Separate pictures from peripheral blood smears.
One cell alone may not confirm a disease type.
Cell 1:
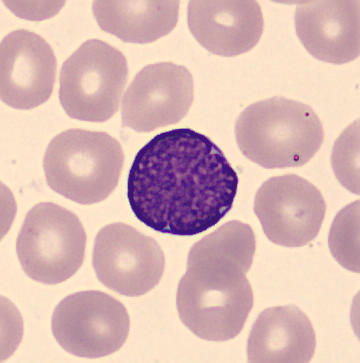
Follicular lymphoma cell.
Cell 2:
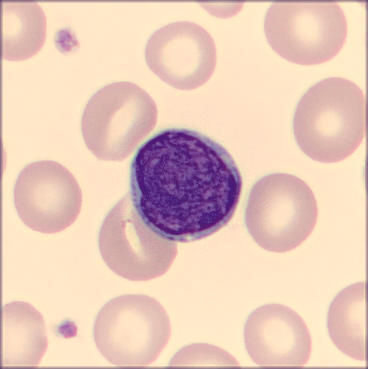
Sézary cell.
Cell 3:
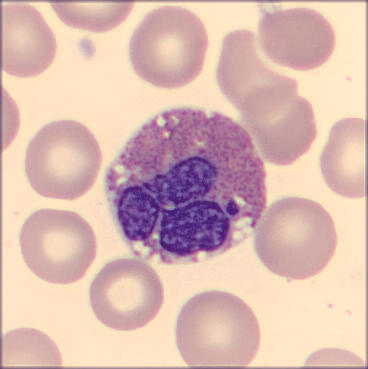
Eosinophil.
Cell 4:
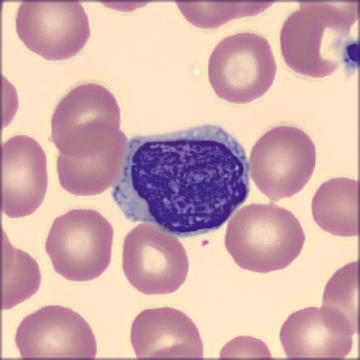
Chronic lymphocytic leukemia cell.